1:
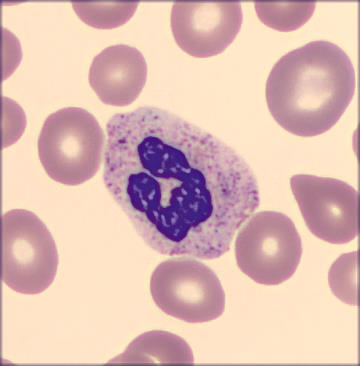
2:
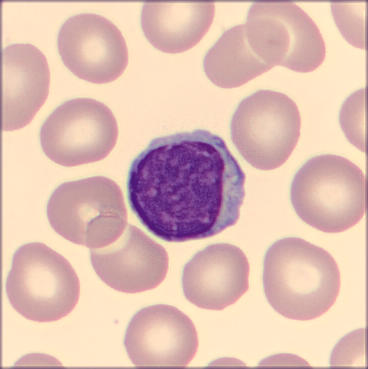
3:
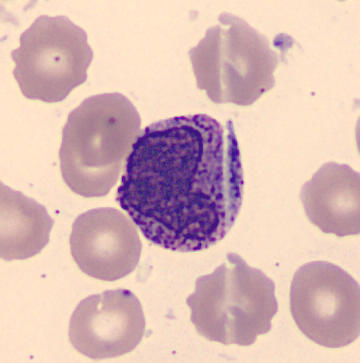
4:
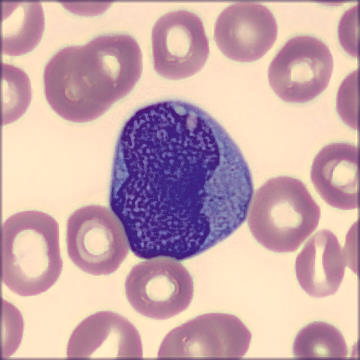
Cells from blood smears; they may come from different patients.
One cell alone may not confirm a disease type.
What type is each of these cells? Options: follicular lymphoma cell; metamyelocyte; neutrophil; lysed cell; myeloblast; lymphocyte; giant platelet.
1: neutrophil
2: lymphocyte
3: metamyelocyte
4: myeloblast